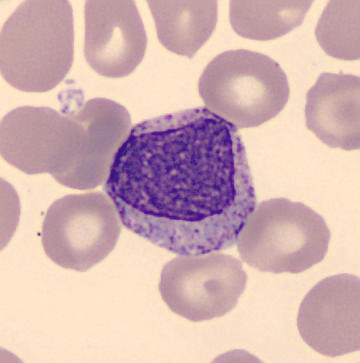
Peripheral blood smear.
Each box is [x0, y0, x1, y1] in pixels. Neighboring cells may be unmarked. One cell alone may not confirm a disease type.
Myelocyte: [104, 103, 256, 255]